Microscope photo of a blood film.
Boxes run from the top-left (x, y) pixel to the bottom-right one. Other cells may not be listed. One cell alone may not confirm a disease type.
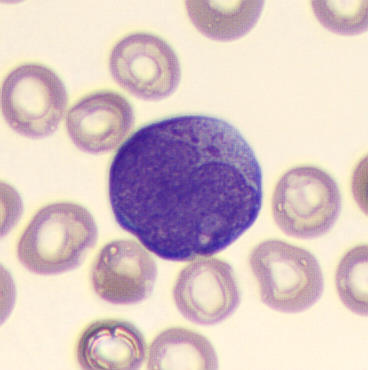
Acute promyelocytic leukemia (AML-M3) cell: (105, 109) to (268, 263)